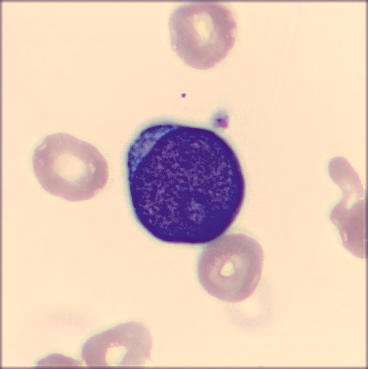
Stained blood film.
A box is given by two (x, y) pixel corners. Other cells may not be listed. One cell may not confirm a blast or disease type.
Lymphoblast: (122, 117)-(247, 246)